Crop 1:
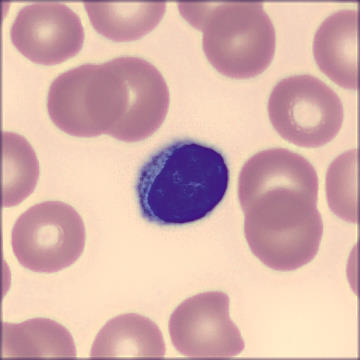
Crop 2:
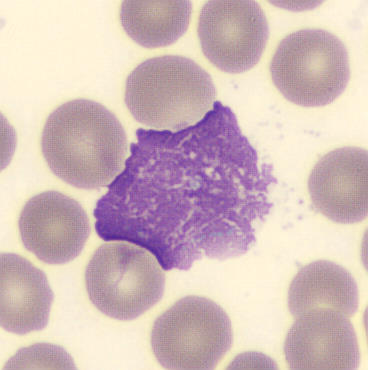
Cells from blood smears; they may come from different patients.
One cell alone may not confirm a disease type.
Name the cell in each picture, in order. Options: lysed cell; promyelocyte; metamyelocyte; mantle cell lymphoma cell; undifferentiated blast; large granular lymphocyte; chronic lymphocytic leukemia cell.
Crop 1: chronic lymphocytic leukemia cell
Crop 2: lysed cell